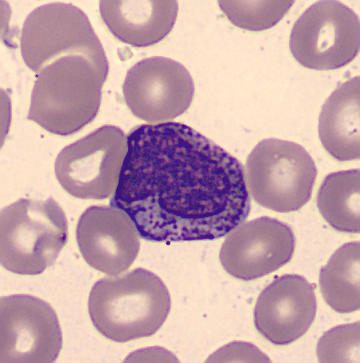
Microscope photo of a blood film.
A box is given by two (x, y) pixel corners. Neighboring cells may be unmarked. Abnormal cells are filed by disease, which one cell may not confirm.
Metamyelocyte: (109, 119)-(251, 244)